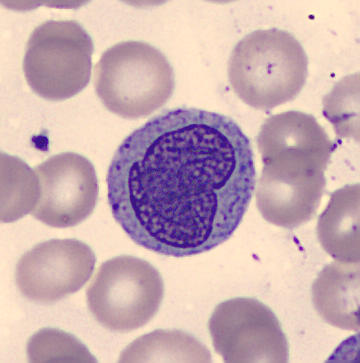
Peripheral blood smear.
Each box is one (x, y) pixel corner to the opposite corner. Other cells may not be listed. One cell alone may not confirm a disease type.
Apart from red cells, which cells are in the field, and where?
Monoblast: (104, 106) to (257, 258)
Monoblast: (313, 331) to (359, 362)